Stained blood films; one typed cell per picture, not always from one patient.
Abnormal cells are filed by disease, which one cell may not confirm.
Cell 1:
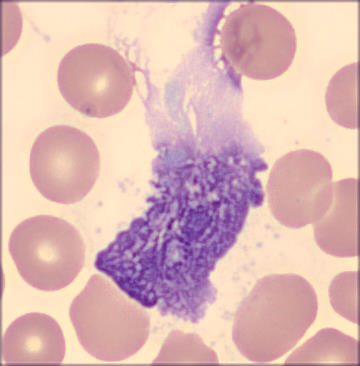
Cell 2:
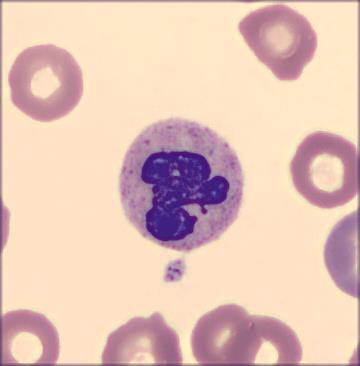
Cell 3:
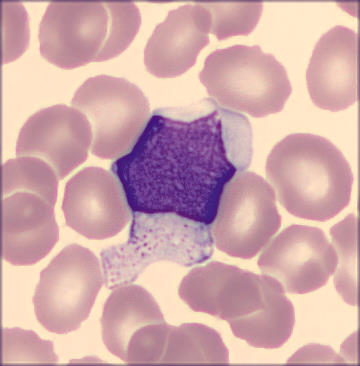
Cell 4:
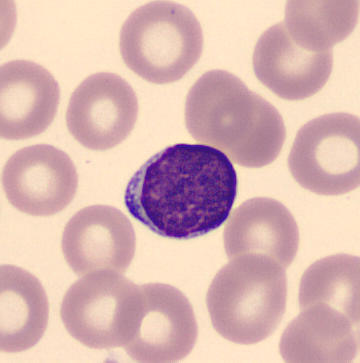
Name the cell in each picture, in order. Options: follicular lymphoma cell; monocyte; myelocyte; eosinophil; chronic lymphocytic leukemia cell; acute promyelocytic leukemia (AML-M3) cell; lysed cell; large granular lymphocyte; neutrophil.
Cell 1: lysed cell
Cell 2: neutrophil
Cell 3: large granular lymphocyte
Cell 4: chronic lymphocytic leukemia cell